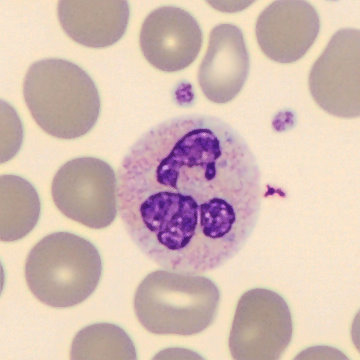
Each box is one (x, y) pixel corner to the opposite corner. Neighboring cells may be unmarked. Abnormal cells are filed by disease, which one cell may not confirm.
Blood smear, cell morphology.
(113, 113) to (263, 274): neutrophil